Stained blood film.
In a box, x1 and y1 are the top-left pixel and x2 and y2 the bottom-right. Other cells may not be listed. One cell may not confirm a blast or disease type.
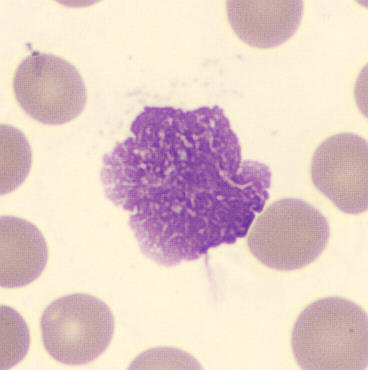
Lysed cell: x1=98 y1=96 x2=271 y2=267